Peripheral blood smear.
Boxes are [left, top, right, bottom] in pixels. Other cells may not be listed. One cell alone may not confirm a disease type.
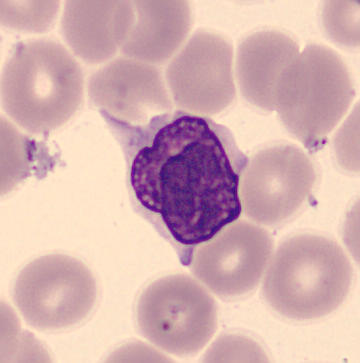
[125, 110, 244, 256]: Sézary cell